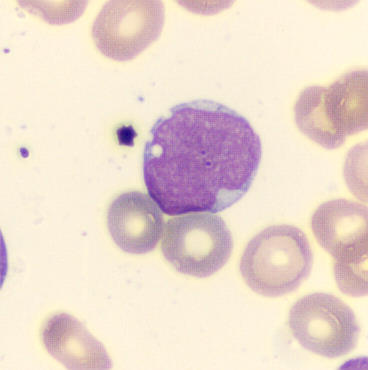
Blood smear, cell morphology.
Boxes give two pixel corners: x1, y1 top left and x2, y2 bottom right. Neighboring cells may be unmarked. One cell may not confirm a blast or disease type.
x1=141 y1=96 x2=264 y2=218: lymphoblast